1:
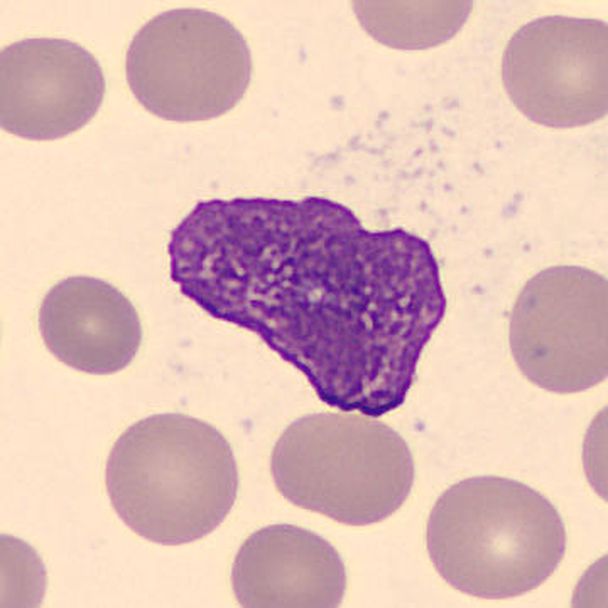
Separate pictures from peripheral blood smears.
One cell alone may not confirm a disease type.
Lysed cell.
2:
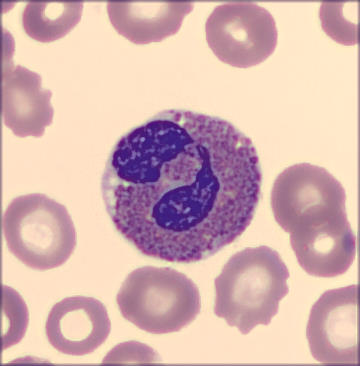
Eosinophil.
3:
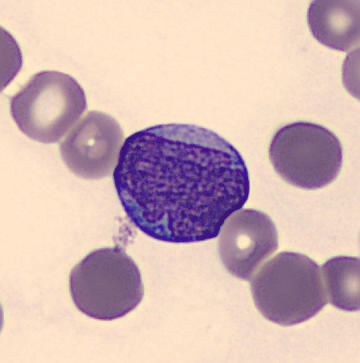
Lymphoblast.